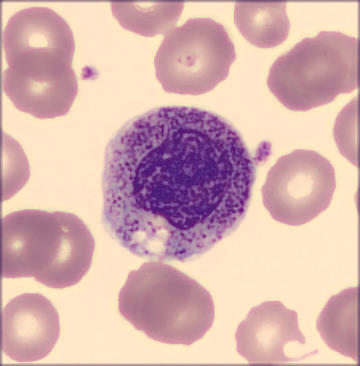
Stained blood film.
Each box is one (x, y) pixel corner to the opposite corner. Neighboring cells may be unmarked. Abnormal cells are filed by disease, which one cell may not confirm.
Myelocyte: (99, 103) to (254, 264)